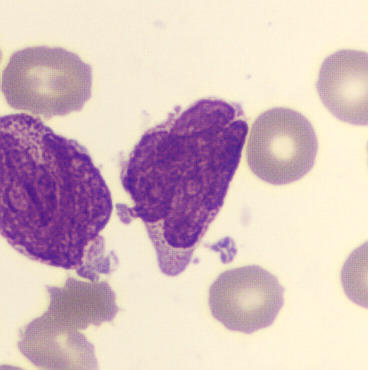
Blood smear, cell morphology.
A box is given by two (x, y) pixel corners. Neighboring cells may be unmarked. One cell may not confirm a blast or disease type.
(0, 110)-(114, 271): acute promyelocytic leukemia (AML-M3) cell
(119, 96)-(253, 277): acute promyelocytic leukemia (AML-M3) cell